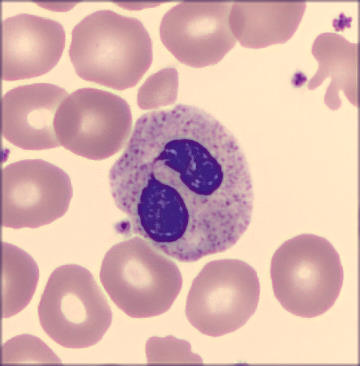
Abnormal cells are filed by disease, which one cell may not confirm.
Microscope photo of a blood film.
Cell type: neutrophil.